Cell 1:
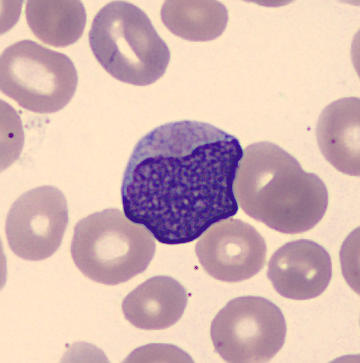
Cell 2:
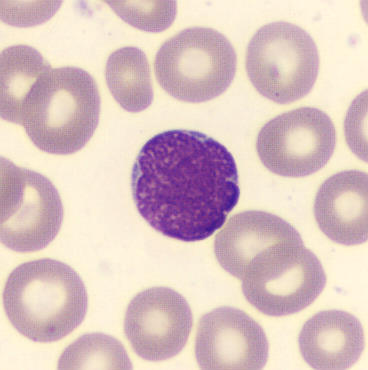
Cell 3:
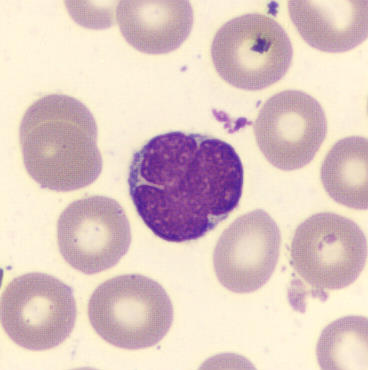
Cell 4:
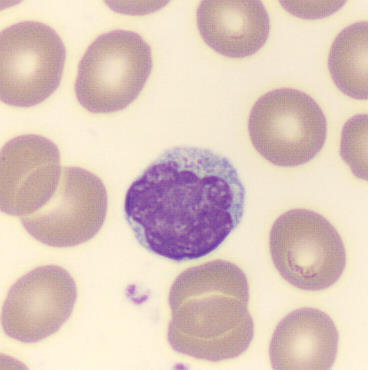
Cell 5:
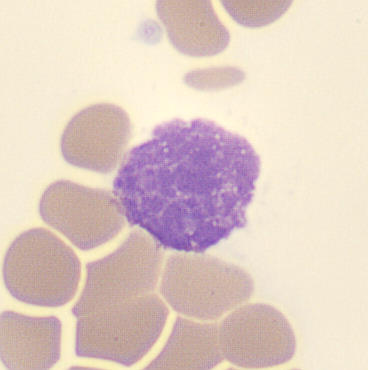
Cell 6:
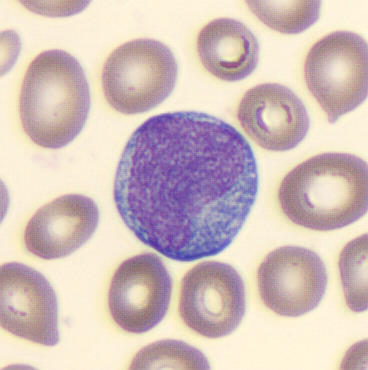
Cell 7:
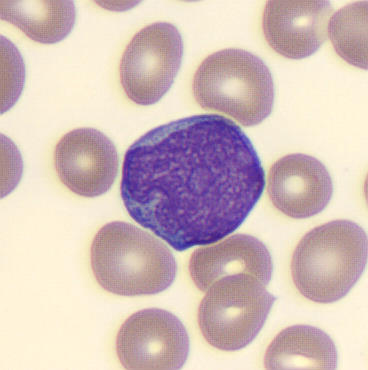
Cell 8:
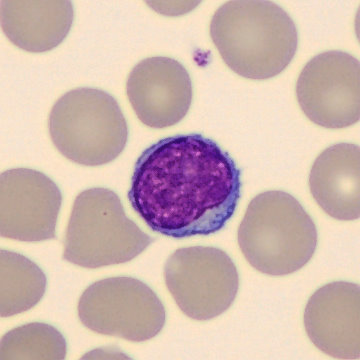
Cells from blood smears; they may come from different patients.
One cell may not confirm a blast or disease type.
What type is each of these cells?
Cell 1: myeloblast
Cell 2: mantle cell lymphoma cell
Cell 3: mantle cell lymphoma cell
Cell 4: large granular lymphocyte
Cell 5: lysed cell
Cell 6: hyperbasophilic/activated lymphocyte
Cell 7: myeloblast
Cell 8: chronic lymphocytic leukemia cell